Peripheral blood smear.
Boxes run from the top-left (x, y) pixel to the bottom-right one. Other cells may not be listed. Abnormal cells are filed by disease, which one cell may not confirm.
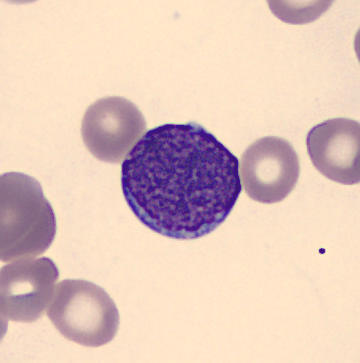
(118, 121) to (242, 240): lymphoblast